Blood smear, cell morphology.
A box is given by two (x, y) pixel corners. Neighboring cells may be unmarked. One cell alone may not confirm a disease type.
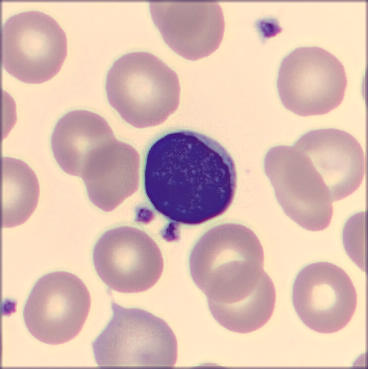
(141, 127)-(237, 224): chronic lymphocytic leukemia cell